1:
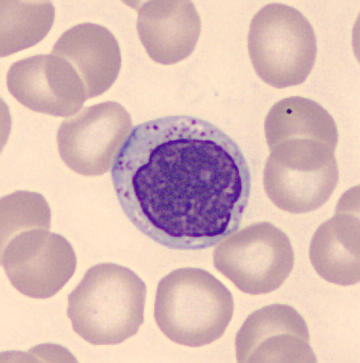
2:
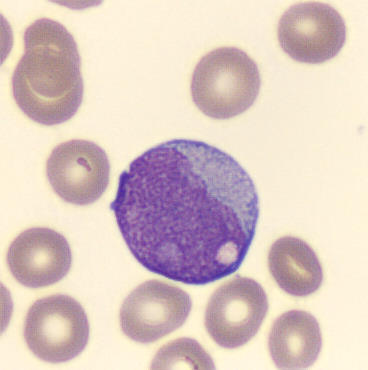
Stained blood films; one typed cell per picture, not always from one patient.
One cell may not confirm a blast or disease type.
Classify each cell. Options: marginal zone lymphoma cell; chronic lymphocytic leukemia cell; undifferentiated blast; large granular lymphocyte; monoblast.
1: large granular lymphocyte
2: undifferentiated blast